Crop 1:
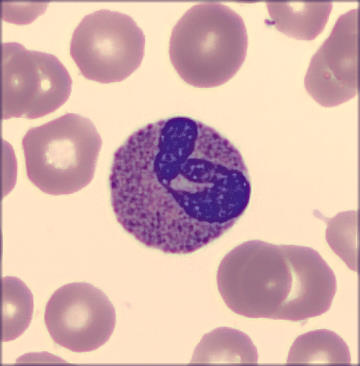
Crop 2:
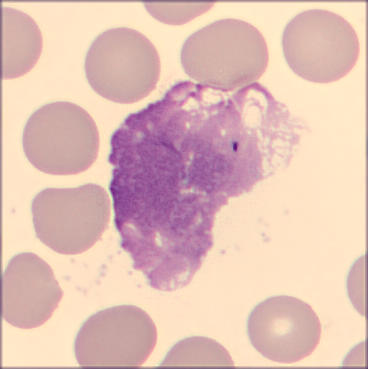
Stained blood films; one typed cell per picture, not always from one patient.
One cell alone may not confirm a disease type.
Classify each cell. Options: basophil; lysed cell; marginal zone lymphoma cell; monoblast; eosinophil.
Crop 1: eosinophil
Crop 2: lysed cell